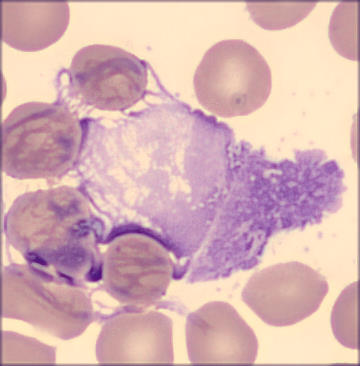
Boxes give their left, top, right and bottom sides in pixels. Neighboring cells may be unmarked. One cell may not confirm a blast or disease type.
Blood smear, cell morphology.
Lysed cell: left=63, top=114, right=342, bottom=254